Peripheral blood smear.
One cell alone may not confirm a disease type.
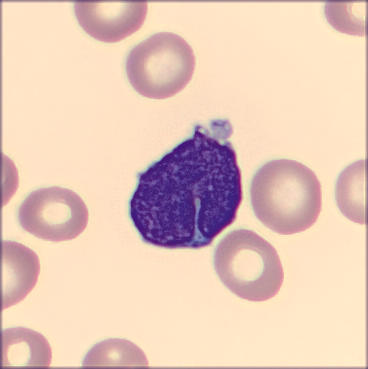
Classified as a lymphoblast.